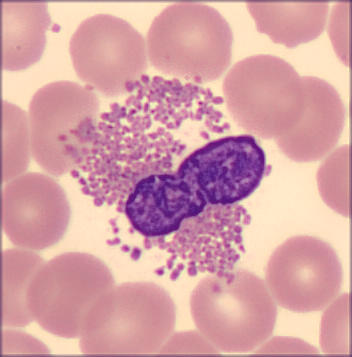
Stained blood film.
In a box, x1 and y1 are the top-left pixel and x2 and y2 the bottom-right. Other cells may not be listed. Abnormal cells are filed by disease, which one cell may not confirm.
Eosinophil: x1=73 y1=71 x2=264 y2=285